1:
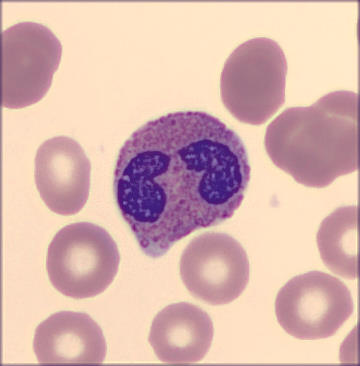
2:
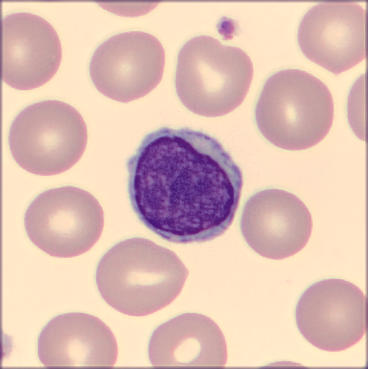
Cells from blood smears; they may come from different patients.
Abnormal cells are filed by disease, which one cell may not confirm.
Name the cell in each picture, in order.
1: eosinophil
2: chronic lymphocytic leukemia cell